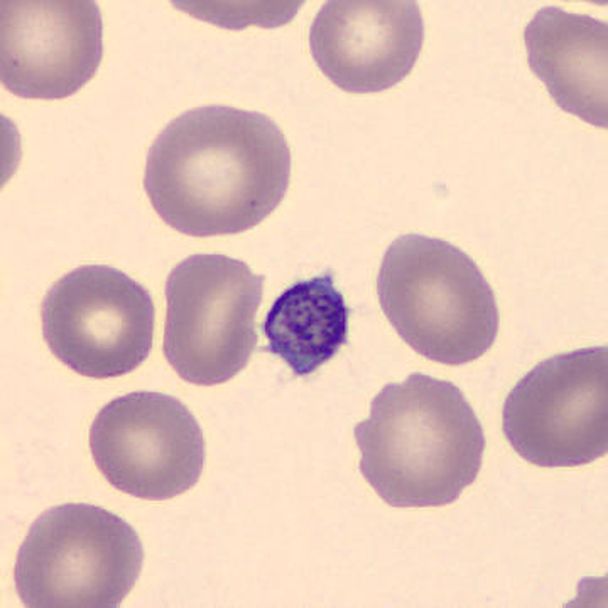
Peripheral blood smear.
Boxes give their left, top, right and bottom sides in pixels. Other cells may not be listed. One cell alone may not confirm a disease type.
Giant platelet: left=247, top=265, right=407, bottom=393